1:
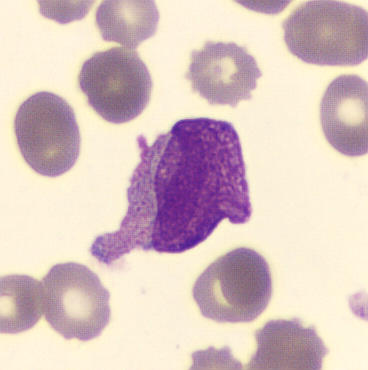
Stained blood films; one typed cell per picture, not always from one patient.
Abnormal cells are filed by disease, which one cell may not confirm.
Acute promyelocytic leukemia (AML-M3) cell.
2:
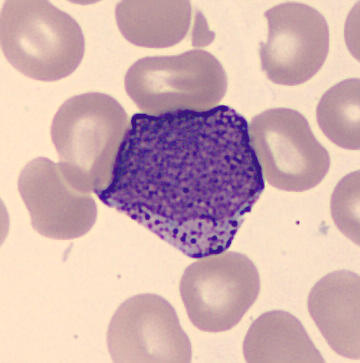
Myelocyte.